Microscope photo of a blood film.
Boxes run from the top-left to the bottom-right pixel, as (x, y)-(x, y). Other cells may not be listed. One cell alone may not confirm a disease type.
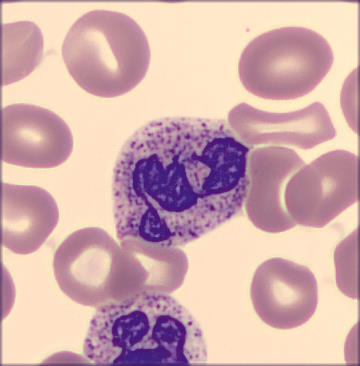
(108, 114)-(250, 257): neutrophil